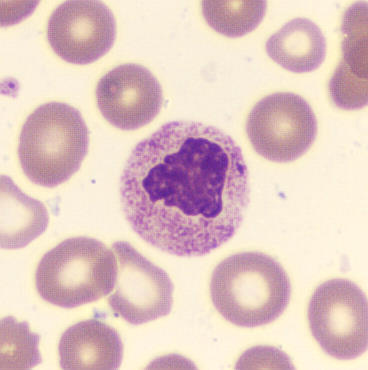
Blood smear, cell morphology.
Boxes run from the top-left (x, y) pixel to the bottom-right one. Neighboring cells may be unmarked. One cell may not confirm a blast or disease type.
(116, 118) to (253, 260): neutrophil